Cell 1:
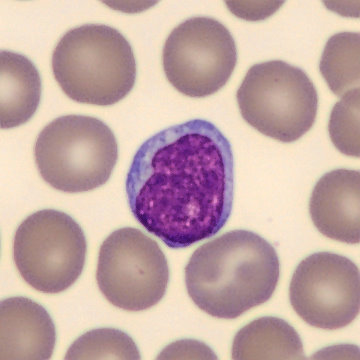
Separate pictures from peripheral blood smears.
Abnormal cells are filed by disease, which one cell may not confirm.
Follicular lymphoma cell.
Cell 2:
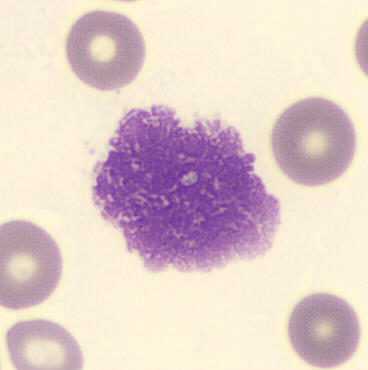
Lysed cell.